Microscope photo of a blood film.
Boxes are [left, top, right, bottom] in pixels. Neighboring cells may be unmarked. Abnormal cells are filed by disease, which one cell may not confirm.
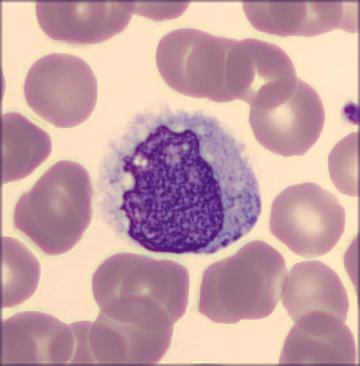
[96, 102, 261, 256]: monocyte